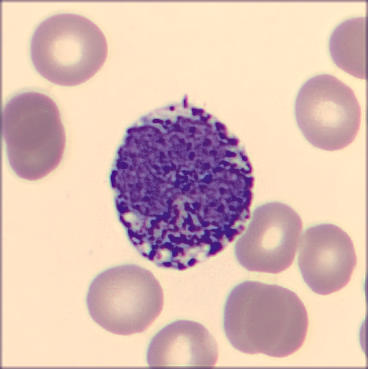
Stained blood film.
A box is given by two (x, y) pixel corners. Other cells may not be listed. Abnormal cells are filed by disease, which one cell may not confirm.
(105, 99)-(256, 274): basophil